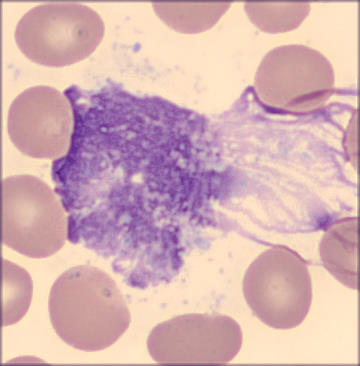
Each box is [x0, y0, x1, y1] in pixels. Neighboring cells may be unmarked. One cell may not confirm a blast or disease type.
Stained blood film.
Lysed cell: [49, 80, 229, 294]